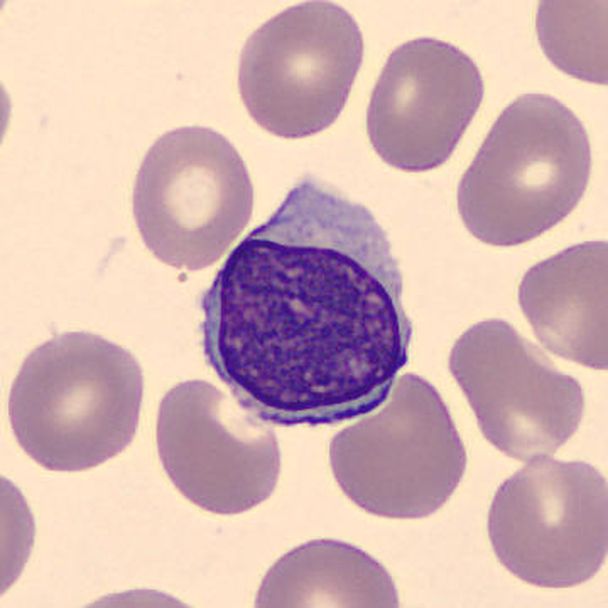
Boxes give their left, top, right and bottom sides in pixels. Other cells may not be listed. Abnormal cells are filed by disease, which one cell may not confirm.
Blood smear, cell morphology.
Marginal zone lymphoma cell: left=201, top=183, right=415, bottom=430